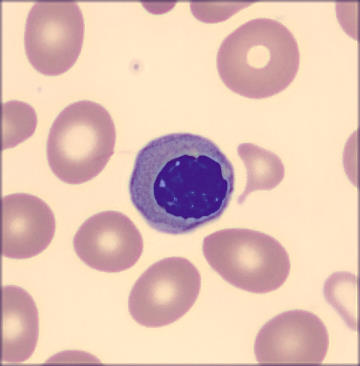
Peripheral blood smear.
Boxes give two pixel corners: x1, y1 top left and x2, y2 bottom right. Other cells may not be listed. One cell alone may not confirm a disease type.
Erythroblast: x1=127 y1=131 x2=235 y2=236